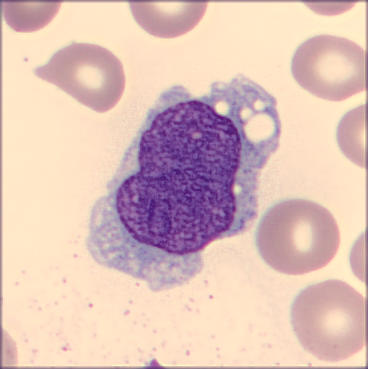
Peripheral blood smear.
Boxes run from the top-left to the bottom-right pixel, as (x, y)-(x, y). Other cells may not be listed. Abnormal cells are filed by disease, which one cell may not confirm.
(87, 76)-(277, 292): monoblast